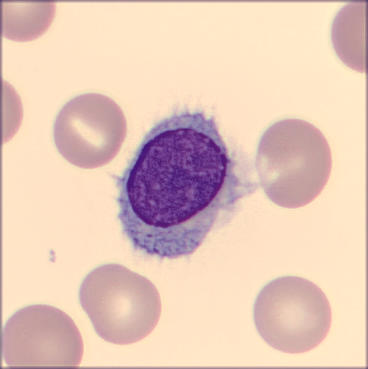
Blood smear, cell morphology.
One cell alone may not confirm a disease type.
This is a marginal zone lymphoma cell.